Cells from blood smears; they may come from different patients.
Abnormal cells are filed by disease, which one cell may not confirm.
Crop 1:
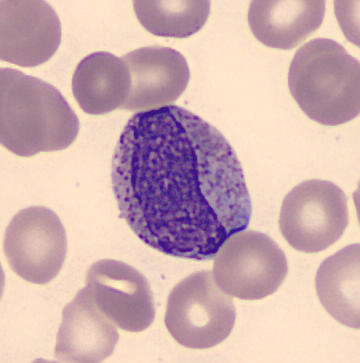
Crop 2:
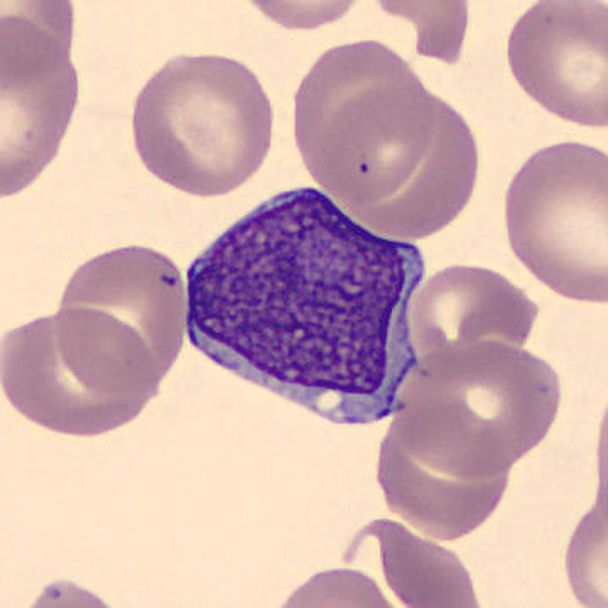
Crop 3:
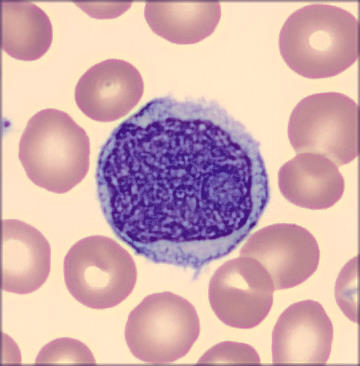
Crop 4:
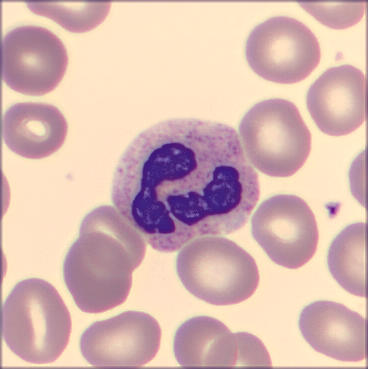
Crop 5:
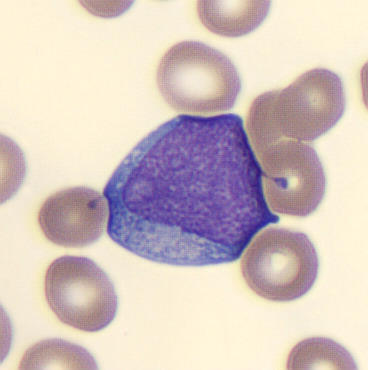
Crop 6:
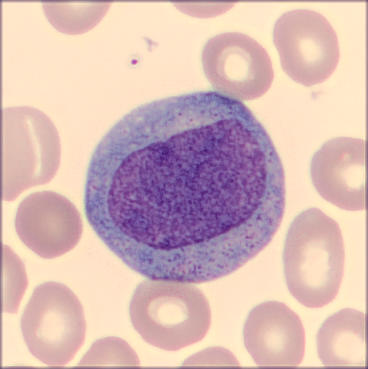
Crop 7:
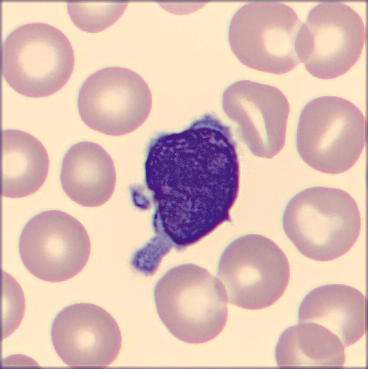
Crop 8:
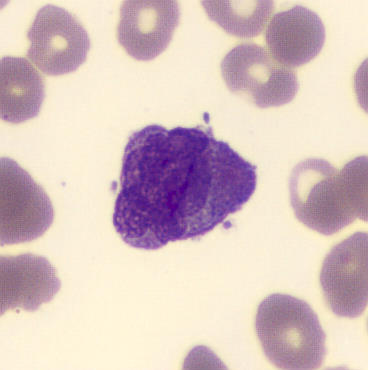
Crop 1: myelocyte
Crop 2: myeloblast
Crop 3: marginal zone lymphoma cell
Crop 4: neutrophil
Crop 5: myeloblast
Crop 6: monoblast
Crop 7: Sézary cell
Crop 8: acute promyelocytic leukemia (AML-M3) cell